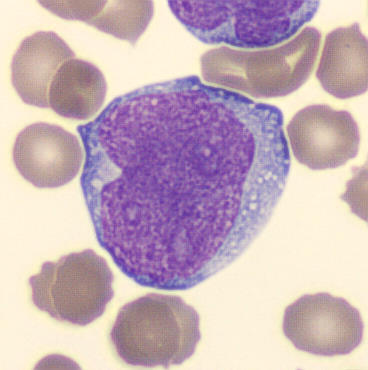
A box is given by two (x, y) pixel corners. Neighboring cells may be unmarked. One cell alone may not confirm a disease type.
Peripheral blood smear.
Monoblast: (76, 69)-(297, 295)